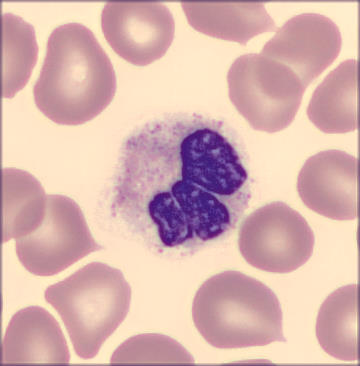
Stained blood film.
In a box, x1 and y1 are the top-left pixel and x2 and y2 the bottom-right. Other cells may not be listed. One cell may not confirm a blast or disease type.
Neutrophil: x1=112 y1=106 x2=252 y2=261